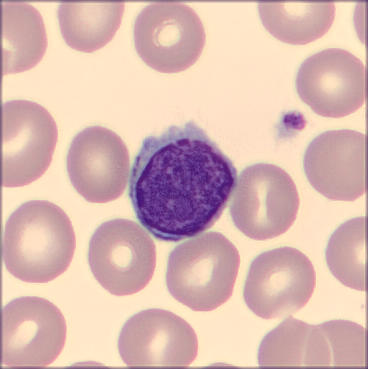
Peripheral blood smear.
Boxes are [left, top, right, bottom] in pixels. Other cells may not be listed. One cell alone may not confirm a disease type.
Chronic lymphocytic leukemia cell: [128, 121, 236, 242]